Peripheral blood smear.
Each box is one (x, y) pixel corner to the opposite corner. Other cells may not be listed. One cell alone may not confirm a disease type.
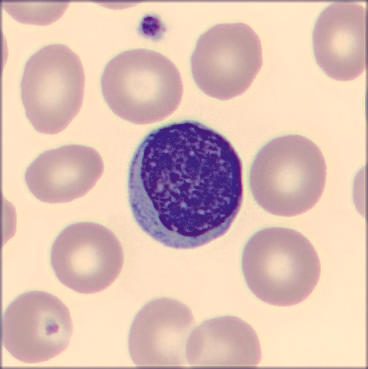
Chronic lymphocytic leukemia cell: (125, 119) to (244, 249)